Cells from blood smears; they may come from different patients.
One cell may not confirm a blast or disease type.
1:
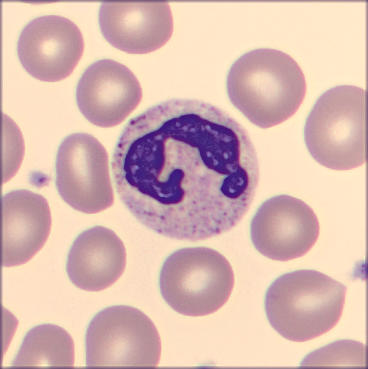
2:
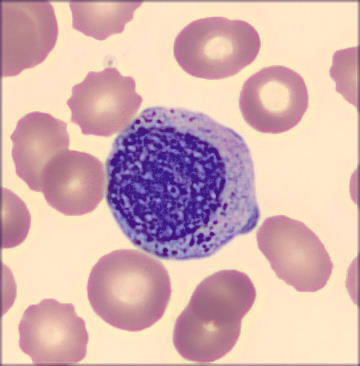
1: neutrophil
2: myelocyte